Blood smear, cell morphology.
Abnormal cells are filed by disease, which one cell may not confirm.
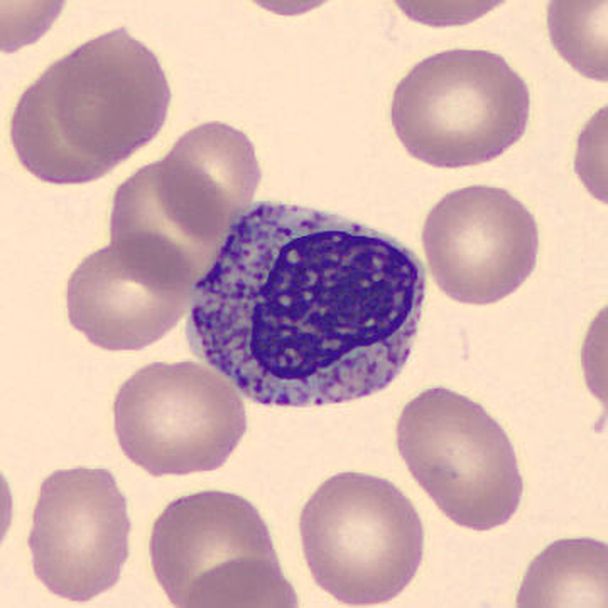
Classified as a myelocyte.